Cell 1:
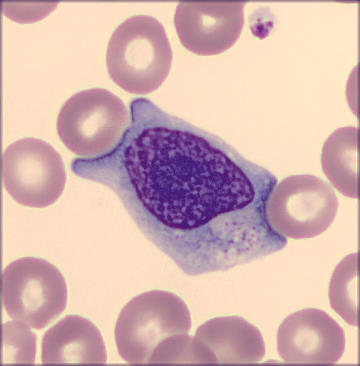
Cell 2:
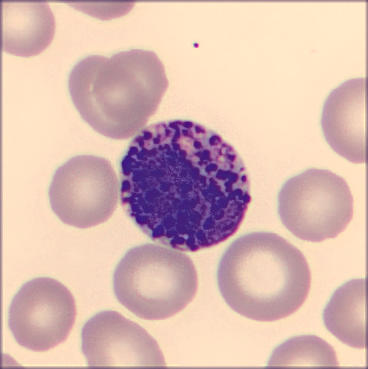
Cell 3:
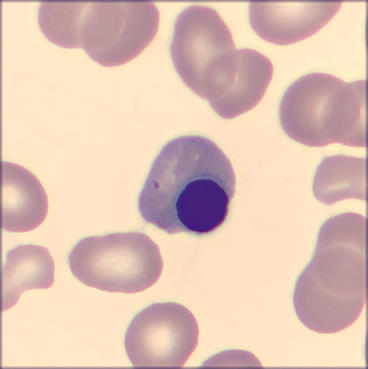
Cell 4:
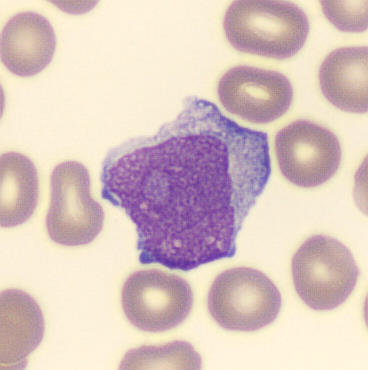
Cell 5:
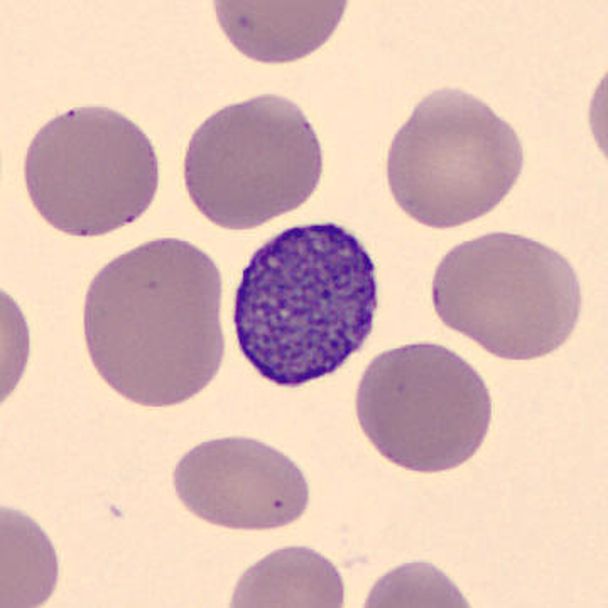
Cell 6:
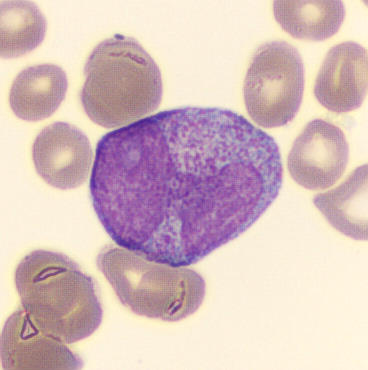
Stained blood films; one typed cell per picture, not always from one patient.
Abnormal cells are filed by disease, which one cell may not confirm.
Cell 1: hyperbasophilic/activated lymphocyte
Cell 2: basophil
Cell 3: erythroblast
Cell 4: undifferentiated blast
Cell 5: giant platelet
Cell 6: acute promyelocytic leukemia (AML-M3) cell